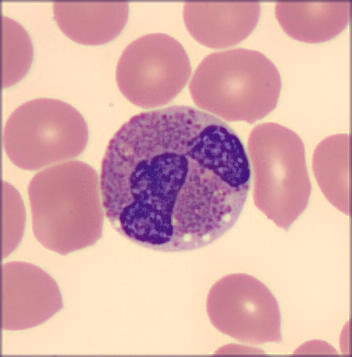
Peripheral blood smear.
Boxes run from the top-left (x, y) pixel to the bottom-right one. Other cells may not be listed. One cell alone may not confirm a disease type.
Eosinophil: (98, 102) to (251, 253)